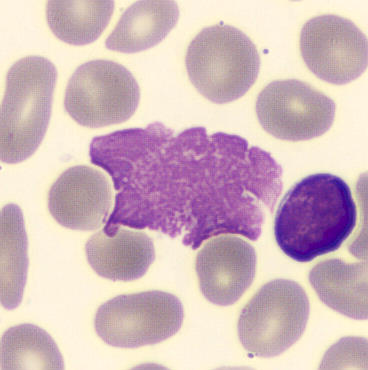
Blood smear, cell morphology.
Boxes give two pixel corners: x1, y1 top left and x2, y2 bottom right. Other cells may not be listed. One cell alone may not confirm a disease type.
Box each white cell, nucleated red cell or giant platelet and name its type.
Lysed cell: x1=70 y1=123 x2=273 y2=244
Chronic lymphocytic leukemia cell: x1=282 y1=162 x2=357 y2=259